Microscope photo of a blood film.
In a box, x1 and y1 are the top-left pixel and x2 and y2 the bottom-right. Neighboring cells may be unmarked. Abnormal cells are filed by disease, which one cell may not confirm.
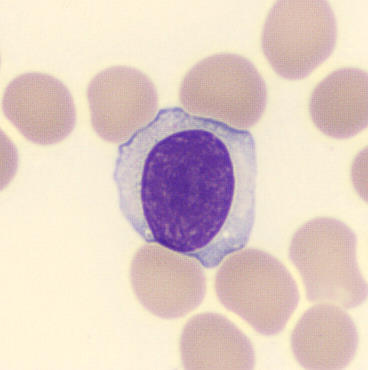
Hyperbasophilic/activated lymphocyte: x1=113 y1=106 x2=257 y2=268